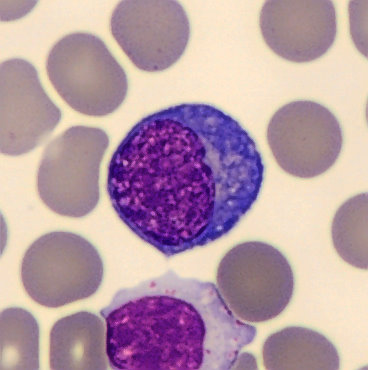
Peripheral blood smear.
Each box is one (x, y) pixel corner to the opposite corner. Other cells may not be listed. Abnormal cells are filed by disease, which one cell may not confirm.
Large granular lymphocyte: (98, 269) to (257, 370)
Hyperbasophilic/activated lymphocyte: (104, 99) to (267, 257)